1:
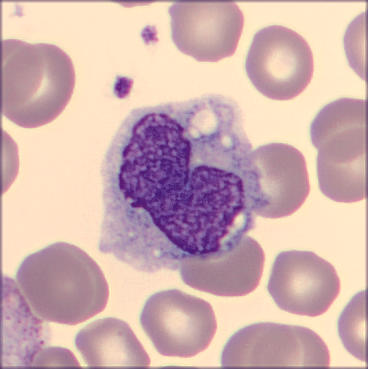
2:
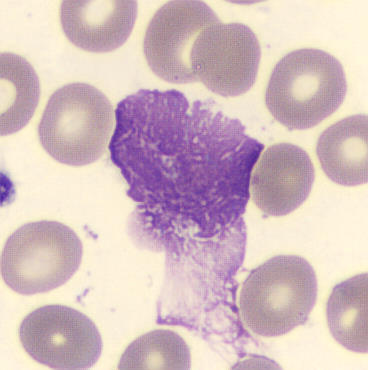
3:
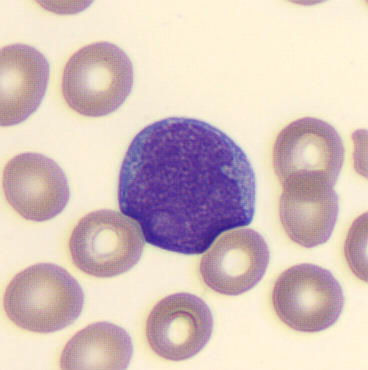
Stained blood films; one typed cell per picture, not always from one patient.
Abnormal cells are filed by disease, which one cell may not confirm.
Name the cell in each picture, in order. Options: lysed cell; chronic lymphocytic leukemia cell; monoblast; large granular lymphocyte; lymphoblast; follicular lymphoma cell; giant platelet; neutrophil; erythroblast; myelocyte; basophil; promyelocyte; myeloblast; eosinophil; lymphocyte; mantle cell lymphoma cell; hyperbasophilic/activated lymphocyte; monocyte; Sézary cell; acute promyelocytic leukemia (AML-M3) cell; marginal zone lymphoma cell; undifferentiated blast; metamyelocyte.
1: monocyte
2: lysed cell
3: myeloblast